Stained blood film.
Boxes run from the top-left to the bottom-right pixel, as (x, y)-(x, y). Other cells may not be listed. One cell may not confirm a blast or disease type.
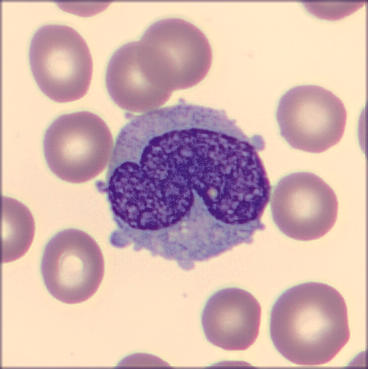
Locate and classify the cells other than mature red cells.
Monocyte: (103, 100)-(271, 269)